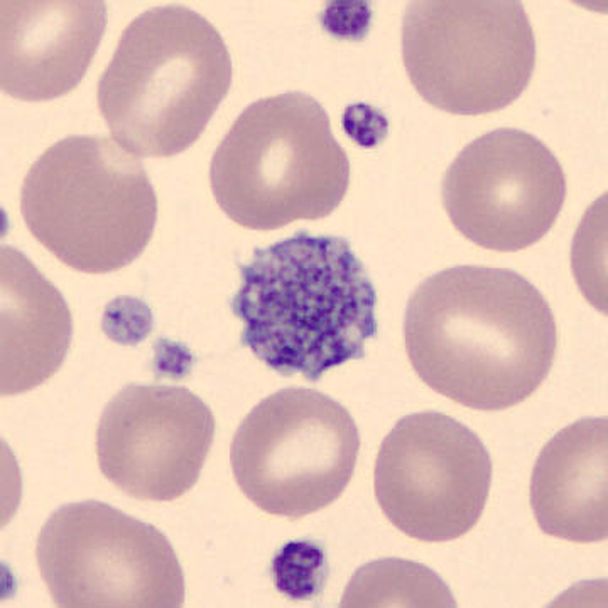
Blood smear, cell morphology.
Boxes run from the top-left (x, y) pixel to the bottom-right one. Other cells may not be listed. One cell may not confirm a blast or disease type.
Giant platelet: (230, 232) to (379, 380)